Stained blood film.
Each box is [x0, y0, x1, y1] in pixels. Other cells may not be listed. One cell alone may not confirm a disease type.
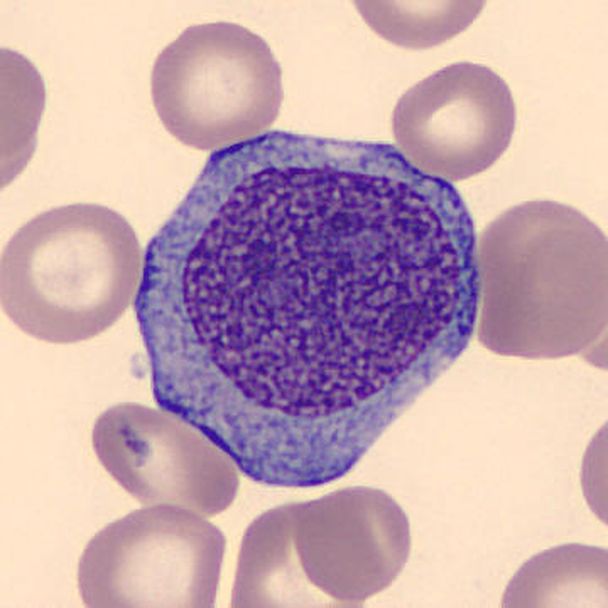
Monoblast: [135, 125, 479, 489]